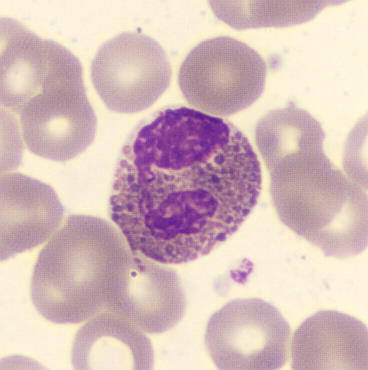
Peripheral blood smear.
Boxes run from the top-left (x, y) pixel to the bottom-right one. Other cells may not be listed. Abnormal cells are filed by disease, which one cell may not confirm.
Eosinophil: (108, 104) to (262, 266)